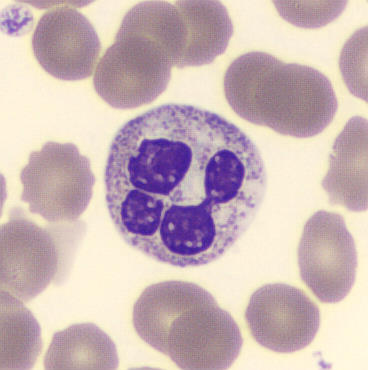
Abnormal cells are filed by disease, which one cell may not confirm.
Peripheral blood smear.
The cell is a neutrophil.